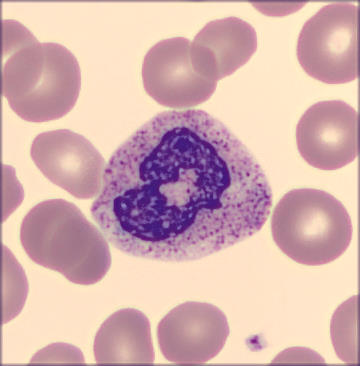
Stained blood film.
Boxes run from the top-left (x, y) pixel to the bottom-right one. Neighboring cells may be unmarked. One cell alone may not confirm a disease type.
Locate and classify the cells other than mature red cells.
Neutrophil: (91, 107) to (272, 264)